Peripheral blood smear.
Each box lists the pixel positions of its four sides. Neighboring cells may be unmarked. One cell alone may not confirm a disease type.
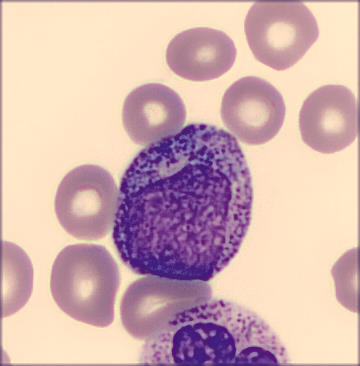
left=110, top=123, right=254, bottom=283: myelocyte